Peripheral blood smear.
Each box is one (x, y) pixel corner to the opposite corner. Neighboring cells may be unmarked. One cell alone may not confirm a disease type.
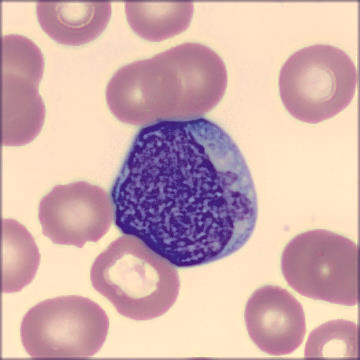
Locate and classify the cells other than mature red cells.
Undifferentiated blast: (108, 114) to (259, 268)